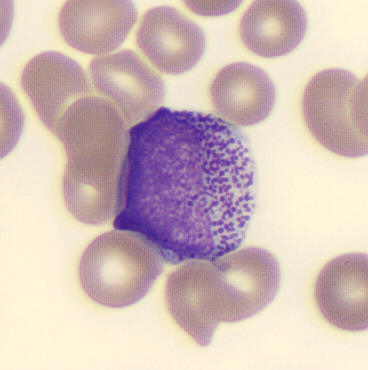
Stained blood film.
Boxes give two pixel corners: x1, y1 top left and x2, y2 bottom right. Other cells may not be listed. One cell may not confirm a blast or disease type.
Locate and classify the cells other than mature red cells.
Promyelocyte: x1=112 y1=104 x2=261 y2=265